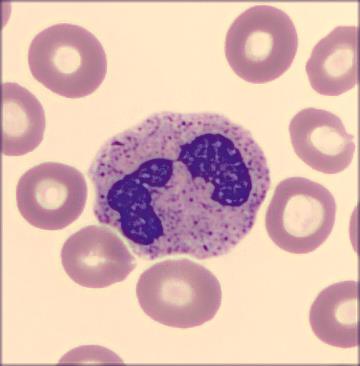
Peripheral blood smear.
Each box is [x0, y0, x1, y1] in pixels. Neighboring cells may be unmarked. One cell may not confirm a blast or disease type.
[88, 107, 269, 263]: neutrophil